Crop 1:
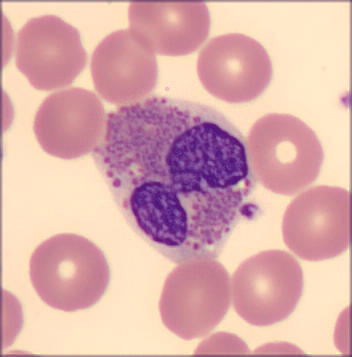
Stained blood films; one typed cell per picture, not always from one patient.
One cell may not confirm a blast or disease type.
Eosinophil.
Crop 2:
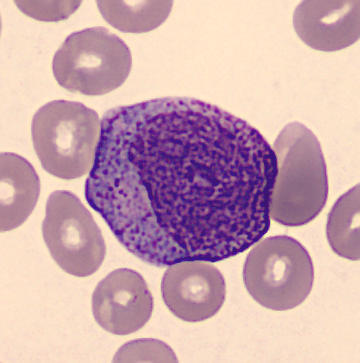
Promyelocyte.
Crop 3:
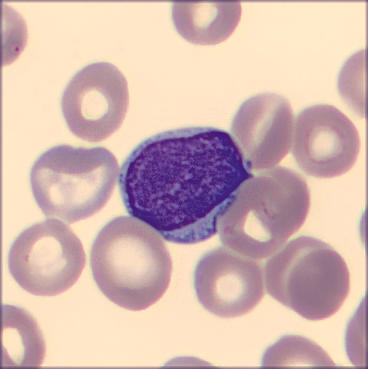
Myeloblast.